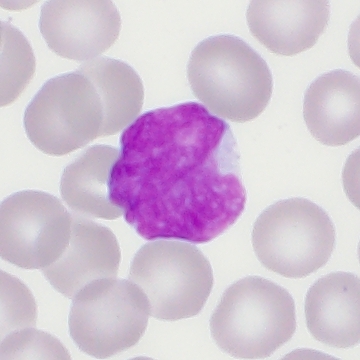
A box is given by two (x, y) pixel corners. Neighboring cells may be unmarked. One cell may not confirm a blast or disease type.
Microscope photo of a blood film.
Follicular lymphoma cell: (106, 98)-(249, 248)